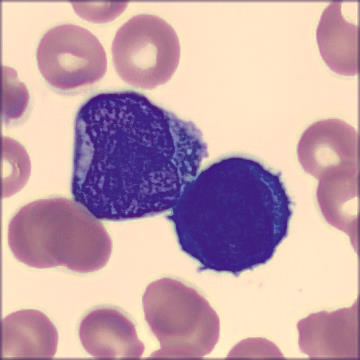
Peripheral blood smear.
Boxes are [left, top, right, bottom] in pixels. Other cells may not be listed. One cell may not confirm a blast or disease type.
Acute promyelocytic leukemia (AML-M3) cell: [68, 87, 205, 221]
Acute promyelocytic leukemia (AML-M3) cell: [171, 153, 293, 276]